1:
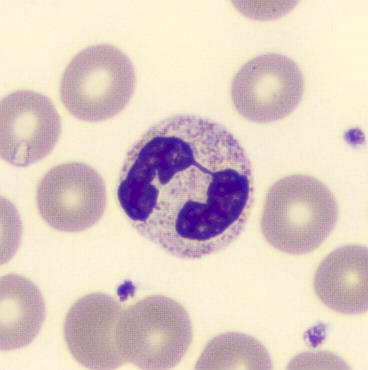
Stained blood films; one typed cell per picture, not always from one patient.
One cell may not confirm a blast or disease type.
Neutrophil.
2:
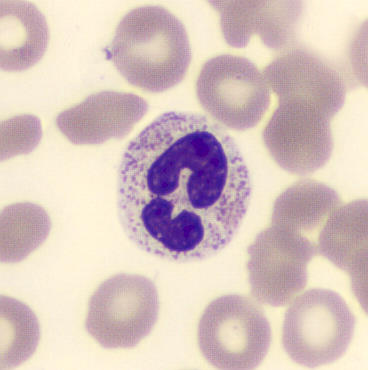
Neutrophil.
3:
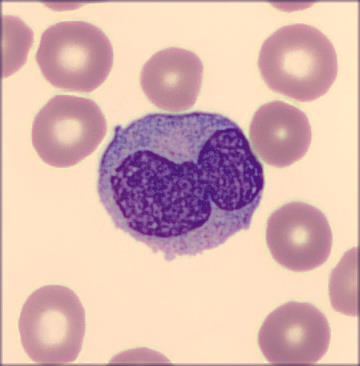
Monocyte.